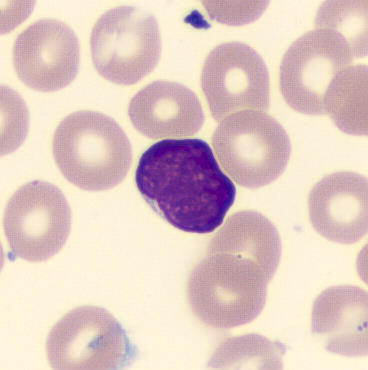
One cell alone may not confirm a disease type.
Peripheral blood smear.
This is a follicular lymphoma cell.